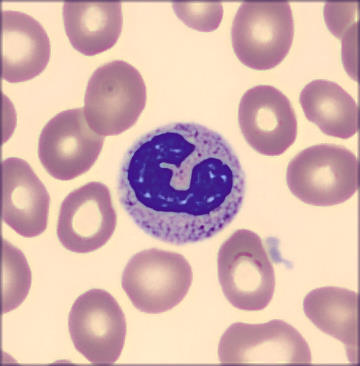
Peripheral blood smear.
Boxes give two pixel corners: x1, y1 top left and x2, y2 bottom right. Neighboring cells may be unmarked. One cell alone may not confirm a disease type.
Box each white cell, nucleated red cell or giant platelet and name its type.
Neutrophil: x1=117 y1=118 x2=247 y2=246